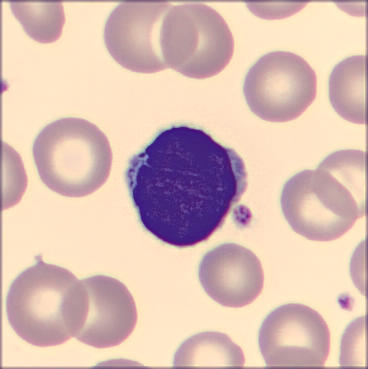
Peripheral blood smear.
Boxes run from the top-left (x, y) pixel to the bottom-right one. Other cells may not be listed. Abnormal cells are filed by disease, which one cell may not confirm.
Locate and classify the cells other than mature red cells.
Sézary cell: (124, 121) to (246, 247)